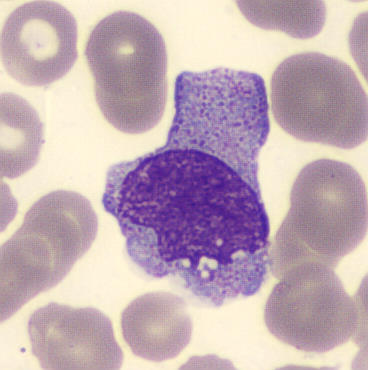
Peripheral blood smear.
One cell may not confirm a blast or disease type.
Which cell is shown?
Monocyte.